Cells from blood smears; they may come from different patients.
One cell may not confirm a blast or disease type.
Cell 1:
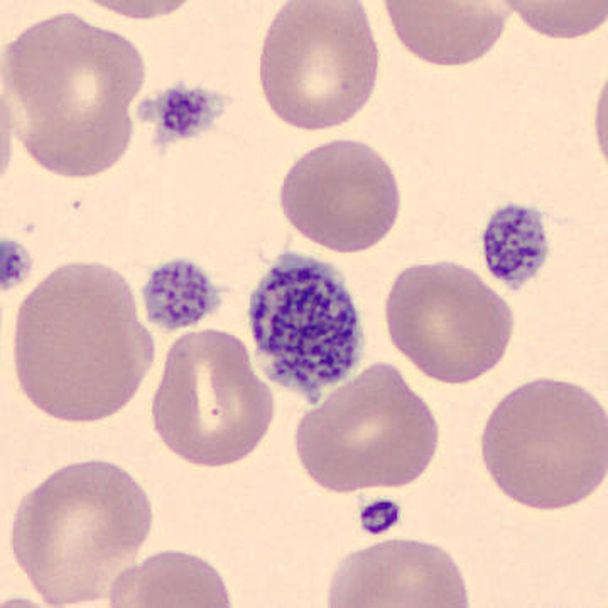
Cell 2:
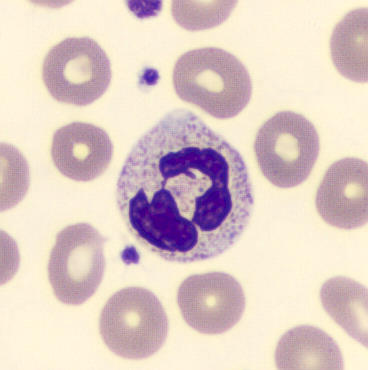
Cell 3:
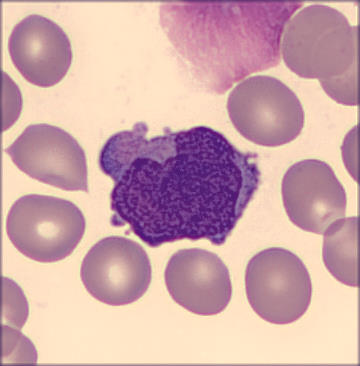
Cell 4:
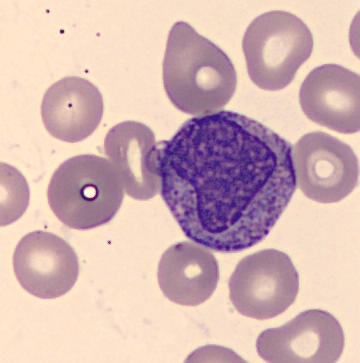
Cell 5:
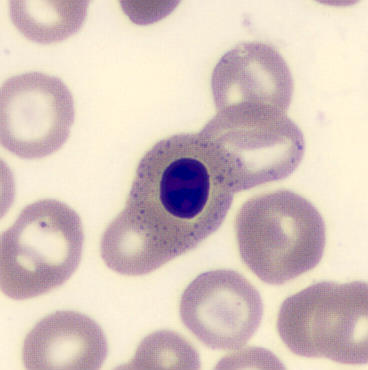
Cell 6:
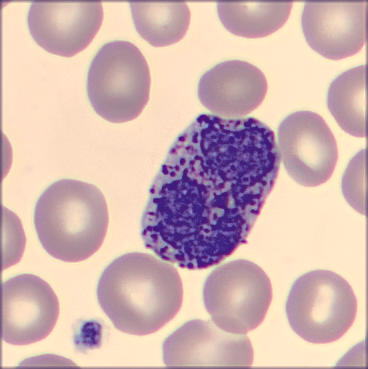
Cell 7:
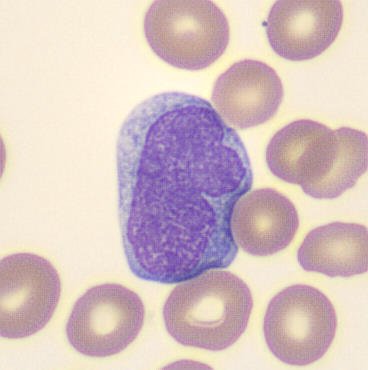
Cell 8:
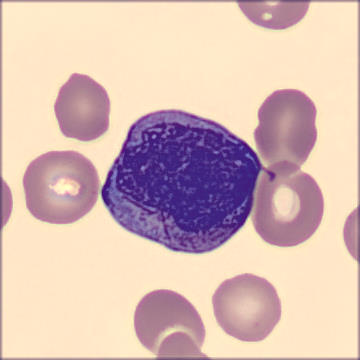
Cell 1: giant platelet
Cell 2: neutrophil
Cell 3: acute promyelocytic leukemia (AML-M3) cell
Cell 4: metamyelocyte
Cell 5: erythroblast
Cell 6: basophil
Cell 7: myeloblast
Cell 8: acute promyelocytic leukemia (AML-M3) cell